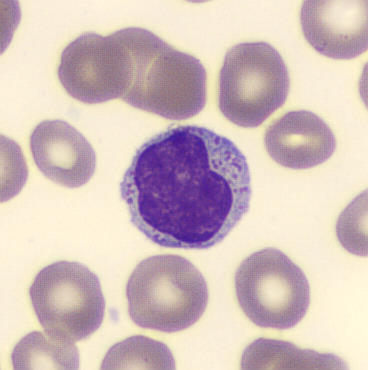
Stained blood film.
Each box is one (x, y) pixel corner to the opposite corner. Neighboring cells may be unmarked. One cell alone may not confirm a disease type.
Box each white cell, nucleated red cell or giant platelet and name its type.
Large granular lymphocyte: (119, 122) to (255, 253)